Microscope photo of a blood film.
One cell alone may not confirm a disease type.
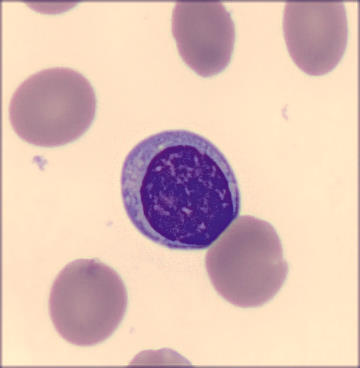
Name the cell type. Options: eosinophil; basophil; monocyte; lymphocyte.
Lymphocyte.